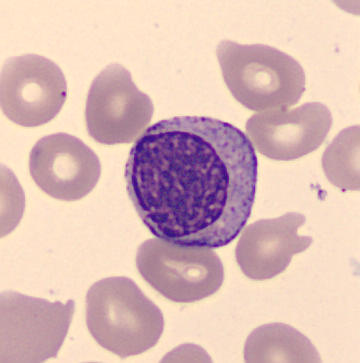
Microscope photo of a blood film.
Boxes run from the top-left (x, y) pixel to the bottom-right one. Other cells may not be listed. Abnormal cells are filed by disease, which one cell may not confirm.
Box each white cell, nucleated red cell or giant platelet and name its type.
Myelocyte: (123, 113) to (259, 252)